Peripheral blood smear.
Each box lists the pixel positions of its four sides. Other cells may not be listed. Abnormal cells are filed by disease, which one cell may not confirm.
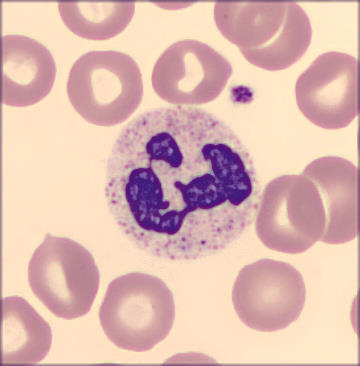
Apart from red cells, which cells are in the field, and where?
Neutrophil: left=104, top=105, right=258, bottom=262